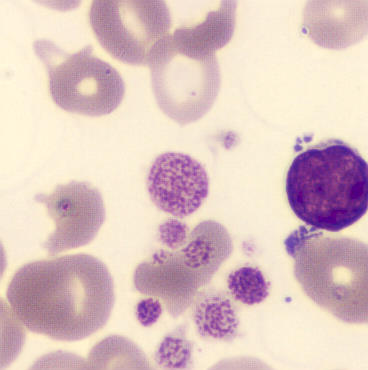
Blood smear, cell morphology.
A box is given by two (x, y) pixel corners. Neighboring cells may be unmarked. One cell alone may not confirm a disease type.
Giant platelet: (132, 121)-(216, 218)